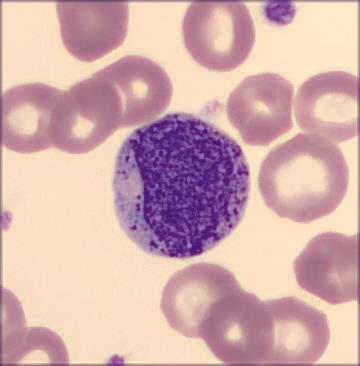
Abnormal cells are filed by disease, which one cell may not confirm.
Stained blood film.
Classified as a myelocyte.